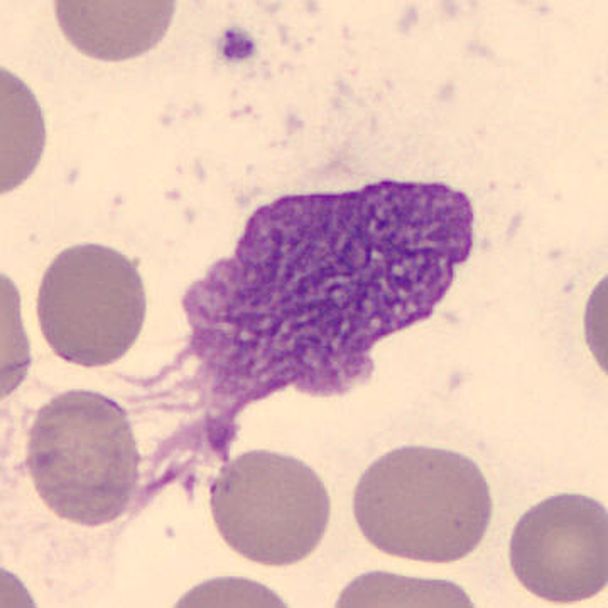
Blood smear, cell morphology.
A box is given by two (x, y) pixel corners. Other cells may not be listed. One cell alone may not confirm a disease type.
(186, 182)-(474, 400): lysed cell